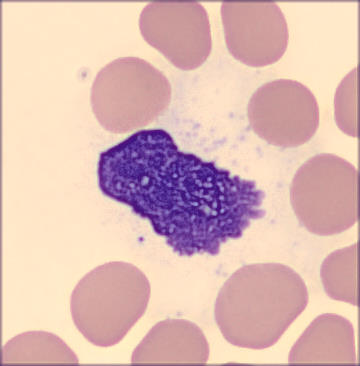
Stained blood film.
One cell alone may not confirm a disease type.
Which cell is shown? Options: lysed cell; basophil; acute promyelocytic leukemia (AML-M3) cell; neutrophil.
Lysed cell.